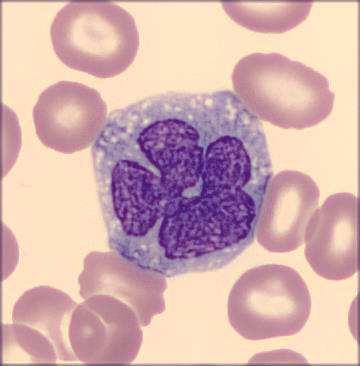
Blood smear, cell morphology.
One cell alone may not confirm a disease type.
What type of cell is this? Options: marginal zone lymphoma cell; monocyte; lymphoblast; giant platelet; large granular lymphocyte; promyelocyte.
This is a monocyte.